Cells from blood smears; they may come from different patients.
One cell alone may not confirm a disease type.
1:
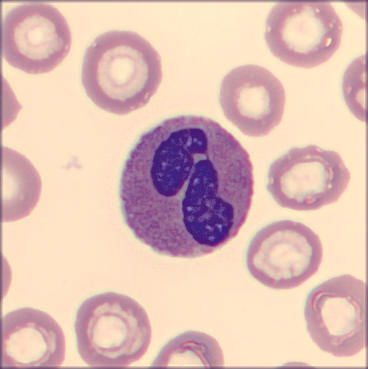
Eosinophil.
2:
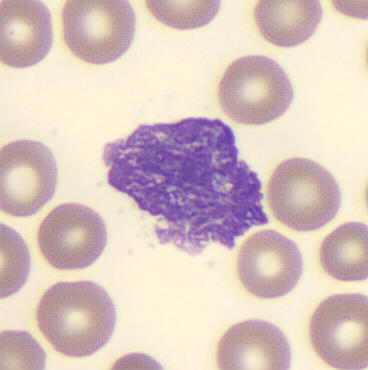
Lysed cell.